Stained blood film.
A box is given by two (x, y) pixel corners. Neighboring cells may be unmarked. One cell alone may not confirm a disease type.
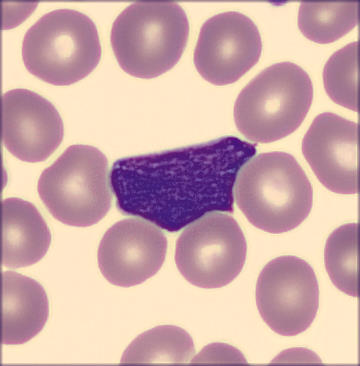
Follicular lymphoma cell: (108, 135)-(256, 233)